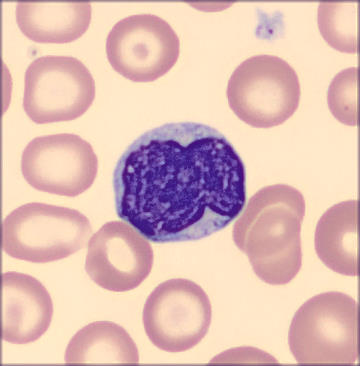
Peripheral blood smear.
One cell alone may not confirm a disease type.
Cell type: follicular lymphoma cell.